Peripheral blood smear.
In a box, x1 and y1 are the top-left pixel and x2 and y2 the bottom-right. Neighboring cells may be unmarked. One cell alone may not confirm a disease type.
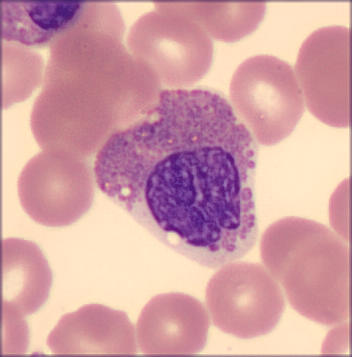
Eosinophil: x1=1 y1=1 x2=95 y2=49
Eosinophil: x1=93 y1=87 x2=260 y2=270